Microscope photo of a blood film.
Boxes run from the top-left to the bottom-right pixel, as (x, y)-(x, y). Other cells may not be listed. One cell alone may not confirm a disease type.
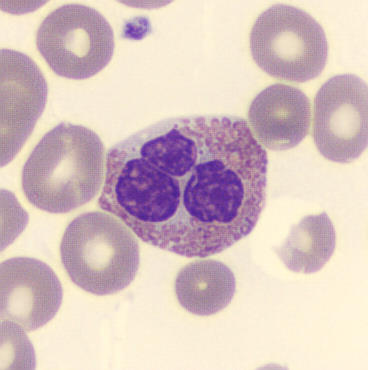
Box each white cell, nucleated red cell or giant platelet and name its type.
Eosinophil: (99, 108)-(271, 259)